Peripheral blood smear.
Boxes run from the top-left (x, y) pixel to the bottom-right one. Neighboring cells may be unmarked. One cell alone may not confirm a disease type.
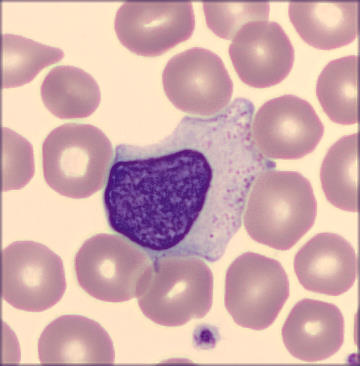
Large granular lymphocyte: (101, 105) to (259, 267)